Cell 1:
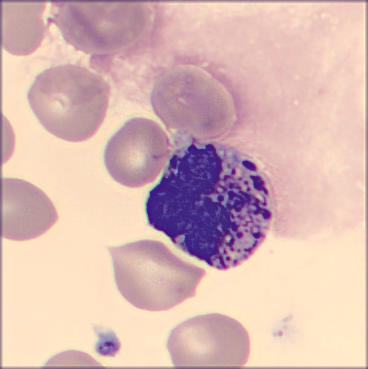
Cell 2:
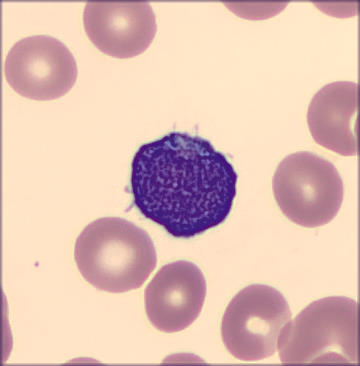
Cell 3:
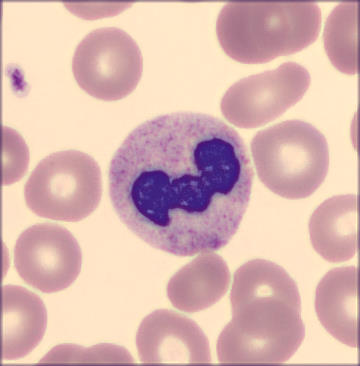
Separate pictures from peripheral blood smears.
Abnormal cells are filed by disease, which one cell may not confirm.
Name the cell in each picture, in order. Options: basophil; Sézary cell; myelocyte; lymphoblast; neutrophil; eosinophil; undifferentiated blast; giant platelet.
Cell 1: basophil
Cell 2: lymphoblast
Cell 3: neutrophil